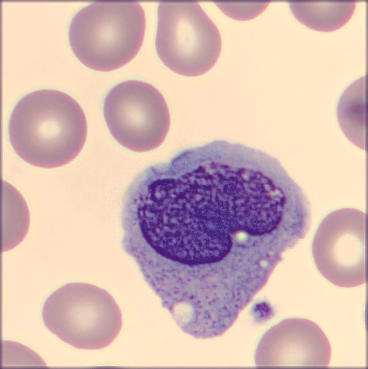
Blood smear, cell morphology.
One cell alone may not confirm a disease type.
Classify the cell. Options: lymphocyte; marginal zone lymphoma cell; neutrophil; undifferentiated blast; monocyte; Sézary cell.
Monocyte.